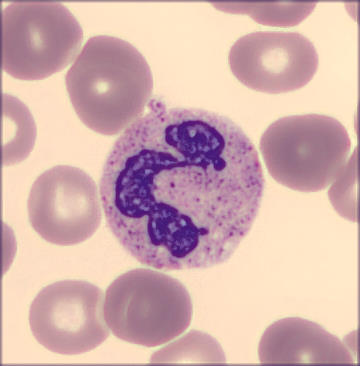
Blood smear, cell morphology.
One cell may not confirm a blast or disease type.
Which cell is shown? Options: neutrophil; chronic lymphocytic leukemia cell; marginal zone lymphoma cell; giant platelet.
The cell is a neutrophil.